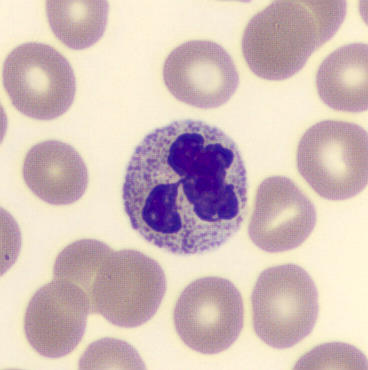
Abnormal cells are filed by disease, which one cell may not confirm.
Blood smear, cell morphology.
Classified as a neutrophil.